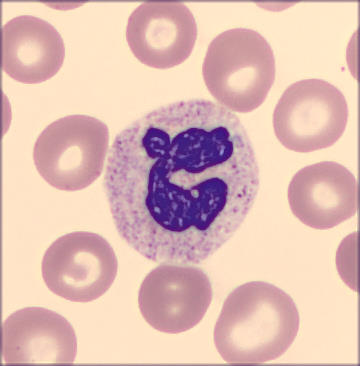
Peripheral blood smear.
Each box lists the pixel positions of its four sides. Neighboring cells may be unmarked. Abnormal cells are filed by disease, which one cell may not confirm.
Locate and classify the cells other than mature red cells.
Neutrophil: left=103, top=96, right=260, bottom=265